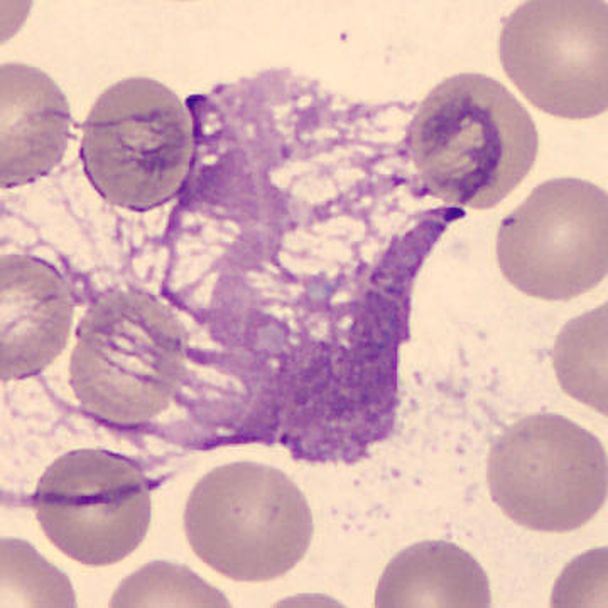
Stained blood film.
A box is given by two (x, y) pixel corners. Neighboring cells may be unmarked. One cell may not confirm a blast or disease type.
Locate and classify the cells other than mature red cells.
Lysed cell: (20, 68)-(475, 459)